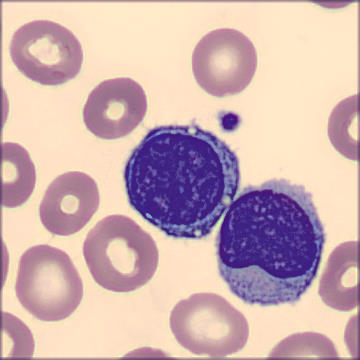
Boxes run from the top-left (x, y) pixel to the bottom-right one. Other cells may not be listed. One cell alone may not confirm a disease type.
Microscope photo of a blood film.
Lymphocyte: (122, 122) to (240, 240)